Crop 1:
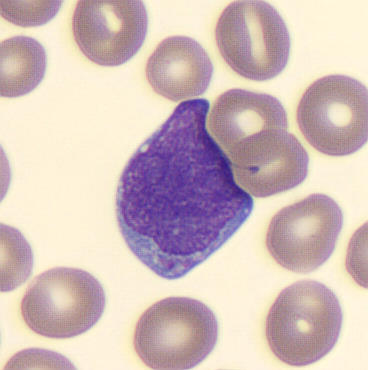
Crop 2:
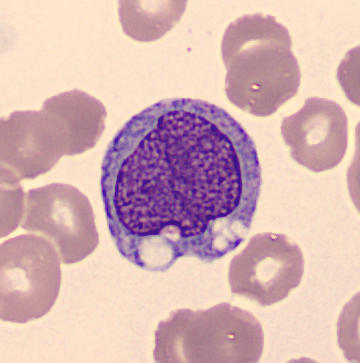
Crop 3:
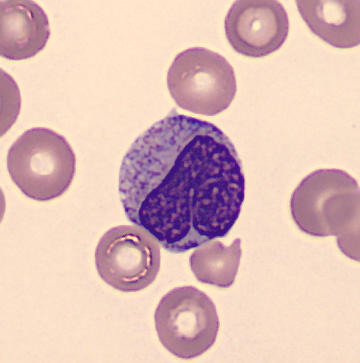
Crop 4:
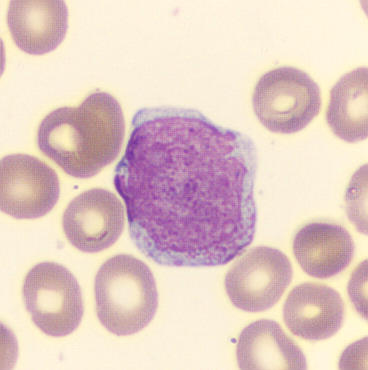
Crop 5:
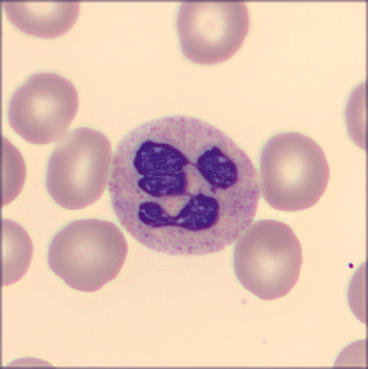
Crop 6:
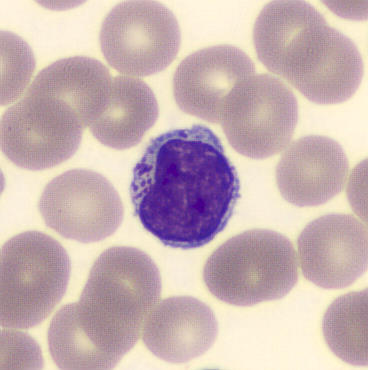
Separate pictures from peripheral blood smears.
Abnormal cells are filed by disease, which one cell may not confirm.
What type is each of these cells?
Crop 1: myeloblast
Crop 2: monoblast
Crop 3: metamyelocyte
Crop 4: acute promyelocytic leukemia (AML-M3) cell
Crop 5: neutrophil
Crop 6: large granular lymphocyte